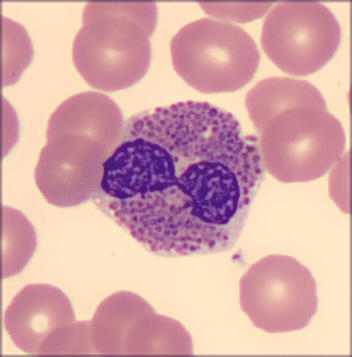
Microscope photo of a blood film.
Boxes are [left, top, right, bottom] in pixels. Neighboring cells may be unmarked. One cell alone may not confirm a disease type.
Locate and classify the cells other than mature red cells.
Eosinophil: [92, 98, 265, 260]